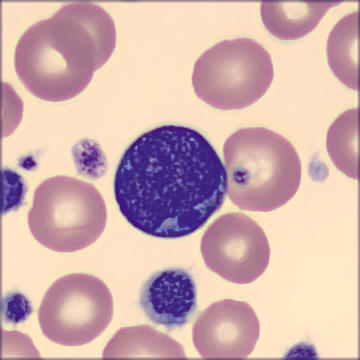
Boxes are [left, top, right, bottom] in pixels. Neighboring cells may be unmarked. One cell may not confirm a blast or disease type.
Peripheral blood smear.
[112, 120, 228, 240]: undifferentiated blast
[273, 340, 324, 358]: myeloblast